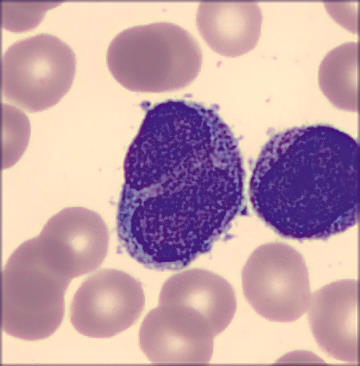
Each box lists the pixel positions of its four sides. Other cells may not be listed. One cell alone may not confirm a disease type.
Stained blood film.
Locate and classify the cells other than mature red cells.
Acute promyelocytic leukemia (AML-M3) cell: left=113, top=99, right=248, bottom=271
Acute promyelocytic leukemia (AML-M3) cell: left=247, top=122, right=359, bottom=241